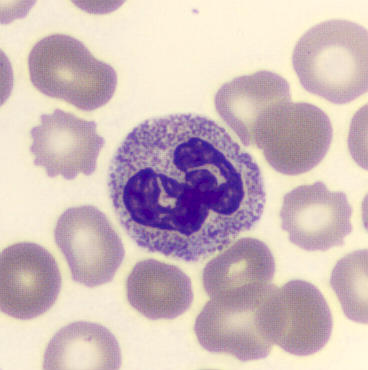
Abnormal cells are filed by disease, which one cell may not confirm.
Stained blood film.
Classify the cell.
This is a neutrophil.